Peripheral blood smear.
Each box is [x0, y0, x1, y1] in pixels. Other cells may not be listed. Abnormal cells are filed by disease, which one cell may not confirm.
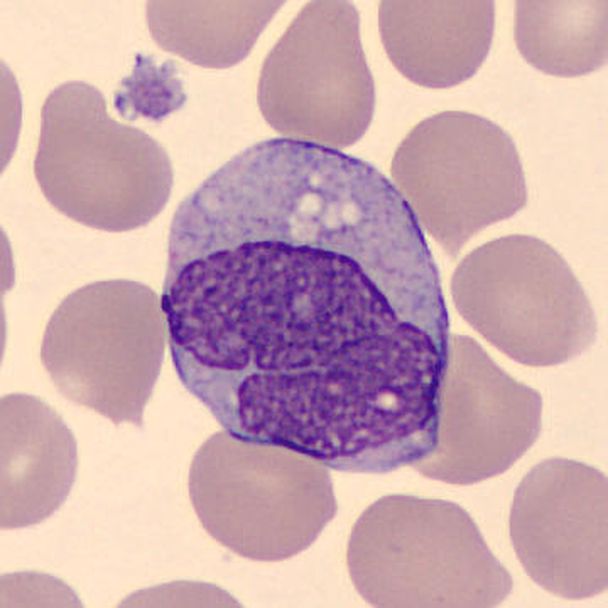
Monocyte: [158, 134, 442, 482]